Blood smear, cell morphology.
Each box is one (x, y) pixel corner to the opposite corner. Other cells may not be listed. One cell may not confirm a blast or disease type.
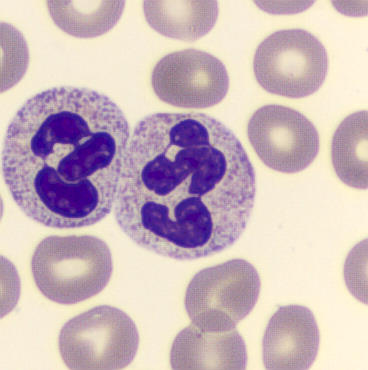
(1, 82) to (131, 231): neutrophil
(114, 108) to (258, 262): neutrophil